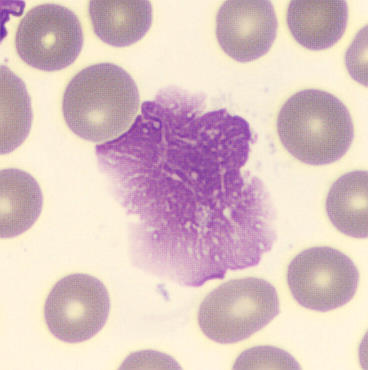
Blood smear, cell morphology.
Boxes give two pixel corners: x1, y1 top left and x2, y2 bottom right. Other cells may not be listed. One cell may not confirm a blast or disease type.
Lysed cell: x1=96 y1=85 x2=275 y2=290